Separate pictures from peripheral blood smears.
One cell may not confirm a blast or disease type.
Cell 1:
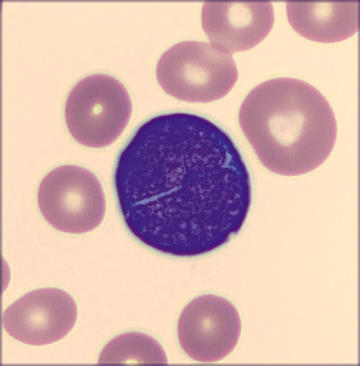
Lymphoblast.
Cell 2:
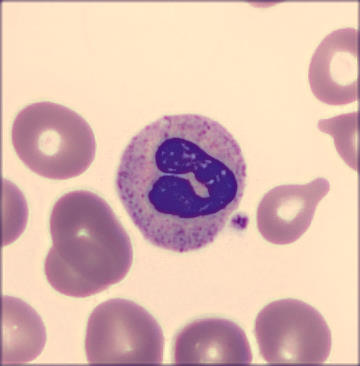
Neutrophil.
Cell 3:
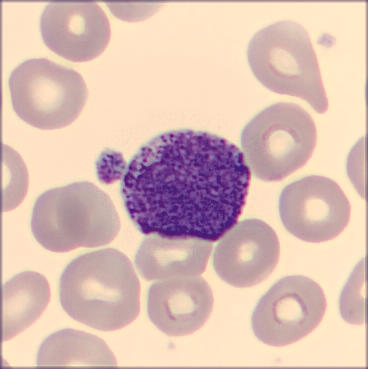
Myelocyte.
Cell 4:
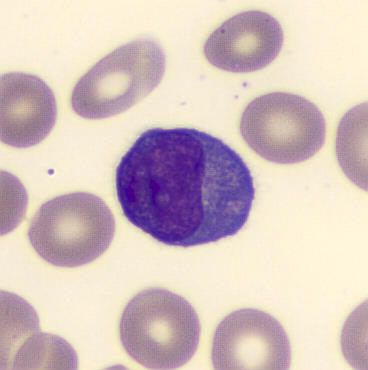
Hyperbasophilic/activated lymphocyte.
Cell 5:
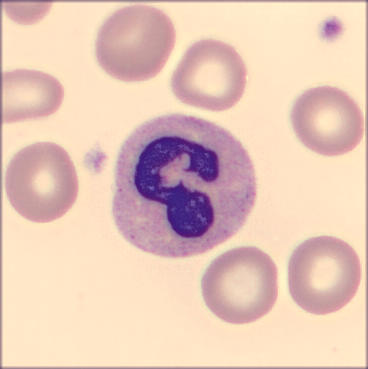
Neutrophil.
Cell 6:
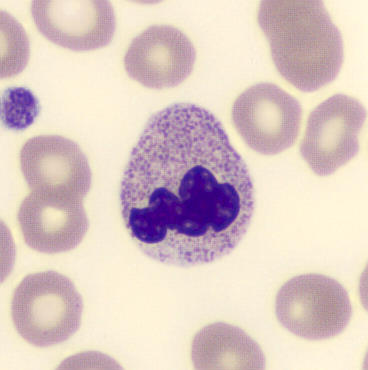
Neutrophil.